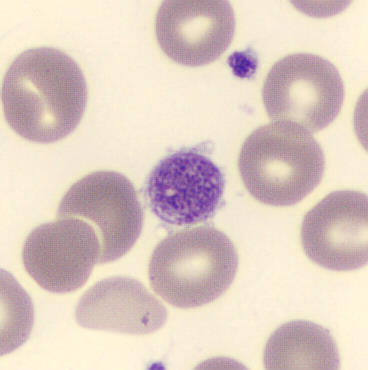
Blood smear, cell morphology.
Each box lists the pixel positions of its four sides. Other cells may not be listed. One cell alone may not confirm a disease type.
Giant platelet: left=145, top=145, right=227, bottom=229